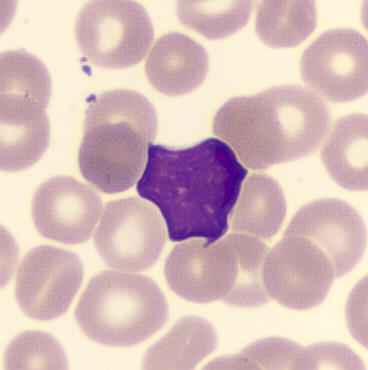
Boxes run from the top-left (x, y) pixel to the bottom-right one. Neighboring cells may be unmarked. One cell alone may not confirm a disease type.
Peripheral blood smear.
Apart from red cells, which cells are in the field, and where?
Follicular lymphoma cell: (138, 137) to (245, 243)